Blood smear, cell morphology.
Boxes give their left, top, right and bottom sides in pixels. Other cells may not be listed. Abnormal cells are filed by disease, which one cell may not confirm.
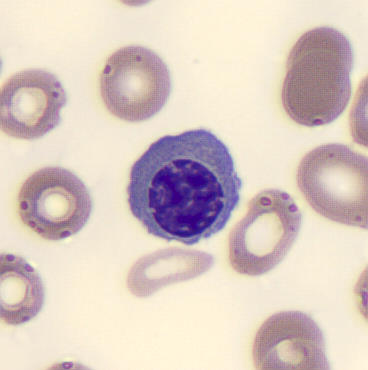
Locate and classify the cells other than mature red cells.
Erythroblast: left=125, top=126, right=243, bottom=247